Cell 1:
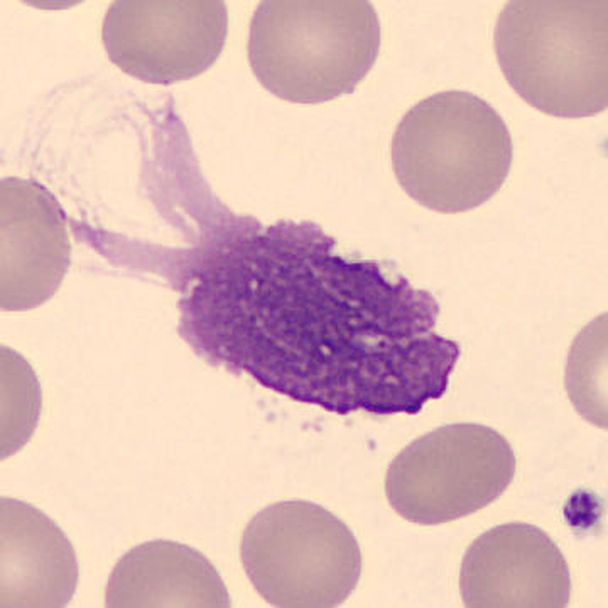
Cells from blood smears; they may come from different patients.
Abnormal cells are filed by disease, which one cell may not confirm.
Lysed cell.
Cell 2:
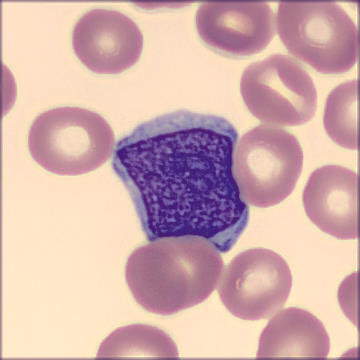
Undifferentiated blast.
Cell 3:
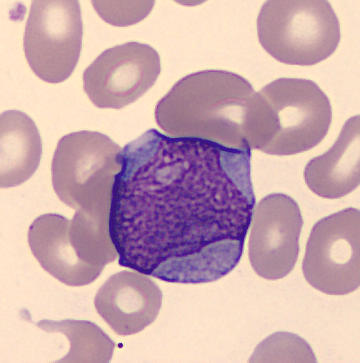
Myeloblast.